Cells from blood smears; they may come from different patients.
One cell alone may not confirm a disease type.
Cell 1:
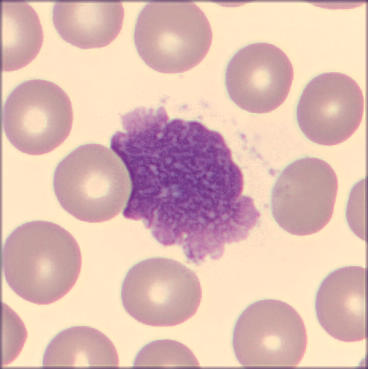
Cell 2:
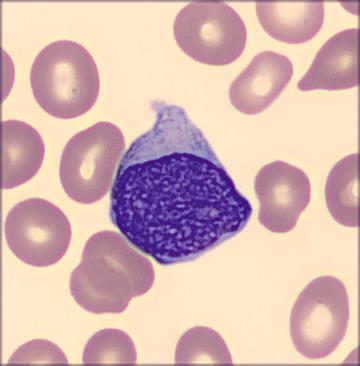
Cell 1: lysed cell
Cell 2: undifferentiated blast